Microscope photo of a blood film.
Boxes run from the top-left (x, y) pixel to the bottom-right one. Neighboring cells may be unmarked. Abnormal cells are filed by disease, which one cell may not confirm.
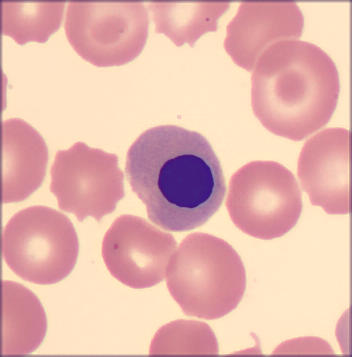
Erythroblast: (126, 124) to (225, 231)